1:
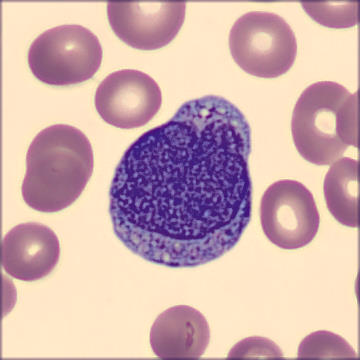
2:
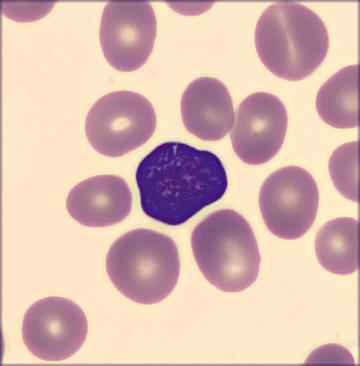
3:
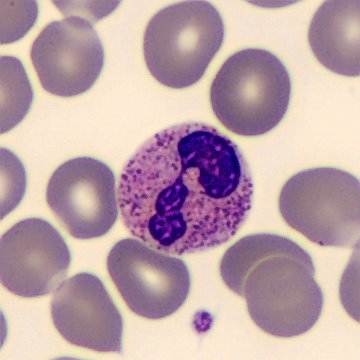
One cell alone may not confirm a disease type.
Stained blood films; one typed cell per picture, not always from one patient.
1: acute promyelocytic leukemia (AML-M3) cell
2: follicular lymphoma cell
3: neutrophil